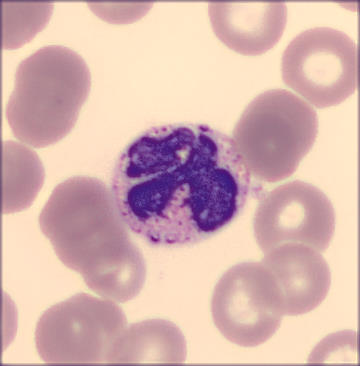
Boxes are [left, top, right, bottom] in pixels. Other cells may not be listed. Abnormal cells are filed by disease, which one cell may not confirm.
Stained blood film.
Basophil: [109, 119, 246, 248]